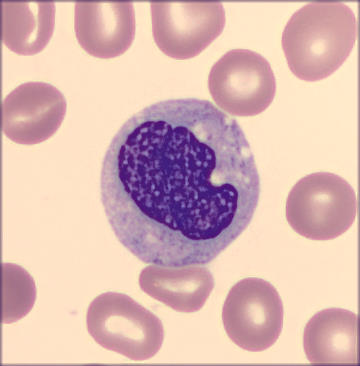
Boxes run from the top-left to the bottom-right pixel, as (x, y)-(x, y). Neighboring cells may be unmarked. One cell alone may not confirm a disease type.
Stained blood film.
Monocyte: (99, 95)-(259, 268)